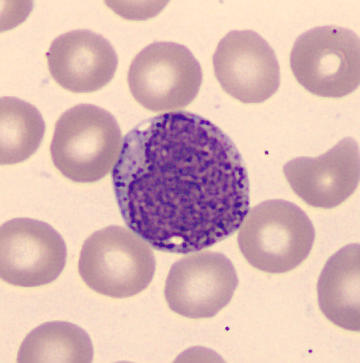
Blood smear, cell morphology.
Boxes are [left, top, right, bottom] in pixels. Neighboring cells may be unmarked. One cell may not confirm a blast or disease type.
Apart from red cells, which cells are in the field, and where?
Myelocyte: [110, 110, 250, 255]